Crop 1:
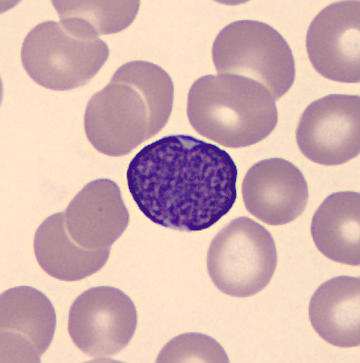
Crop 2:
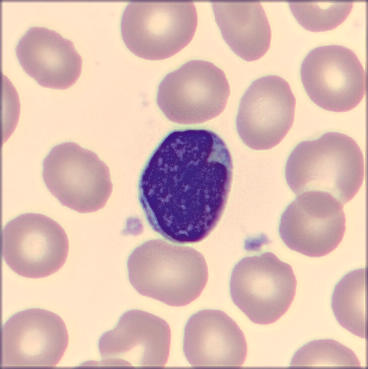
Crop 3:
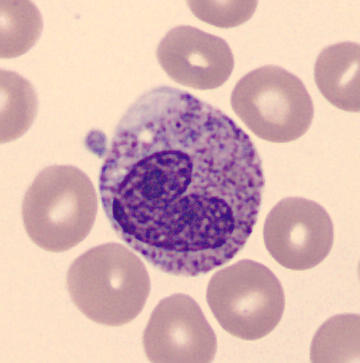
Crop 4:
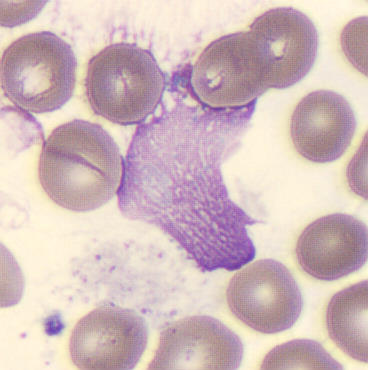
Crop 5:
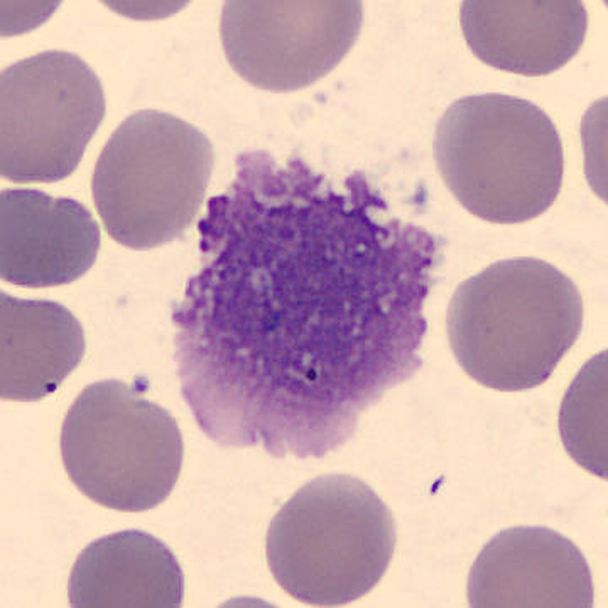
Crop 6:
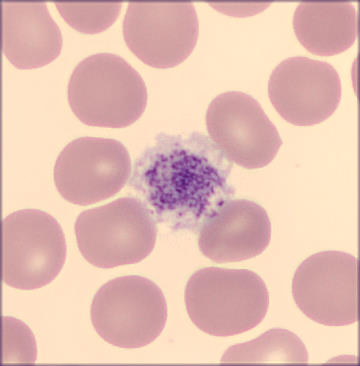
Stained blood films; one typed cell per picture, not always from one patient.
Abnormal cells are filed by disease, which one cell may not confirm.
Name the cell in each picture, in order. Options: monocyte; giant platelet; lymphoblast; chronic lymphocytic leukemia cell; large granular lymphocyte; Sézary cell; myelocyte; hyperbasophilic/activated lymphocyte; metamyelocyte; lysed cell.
Crop 1: lymphoblast
Crop 2: chronic lymphocytic leukemia cell
Crop 3: metamyelocyte
Crop 4: lysed cell
Crop 5: lysed cell
Crop 6: giant platelet